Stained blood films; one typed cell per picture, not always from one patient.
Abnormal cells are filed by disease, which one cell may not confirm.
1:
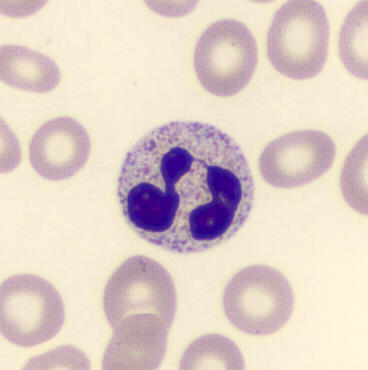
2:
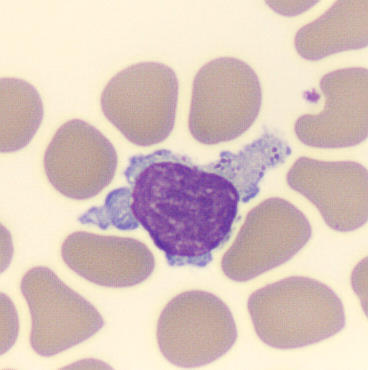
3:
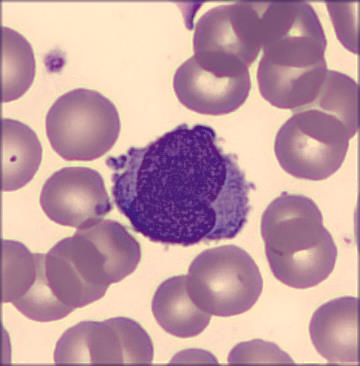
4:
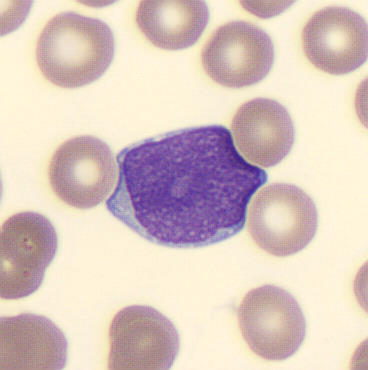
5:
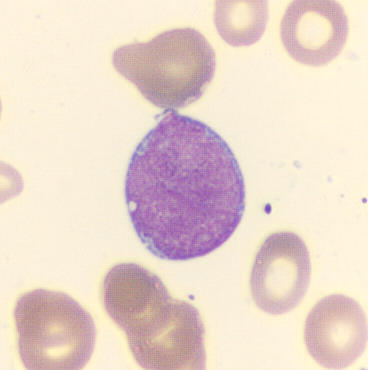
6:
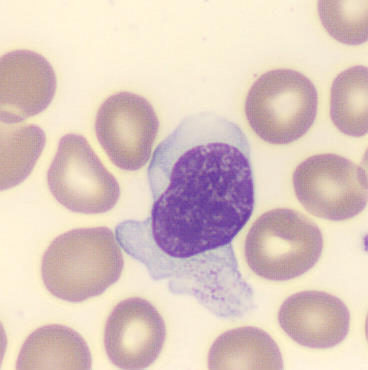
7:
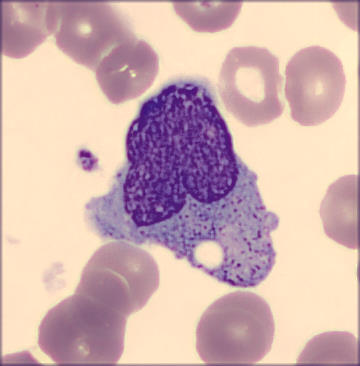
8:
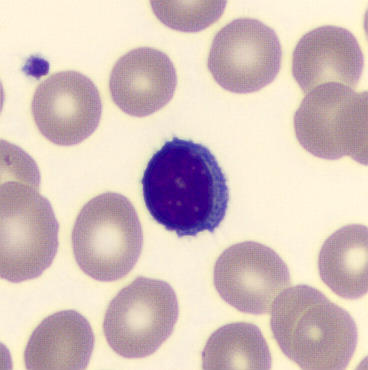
1: neutrophil
2: large granular lymphocyte
3: acute promyelocytic leukemia (AML-M3) cell
4: undifferentiated blast
5: lymphoblast
6: large granular lymphocyte
7: monocyte
8: lymphocyte